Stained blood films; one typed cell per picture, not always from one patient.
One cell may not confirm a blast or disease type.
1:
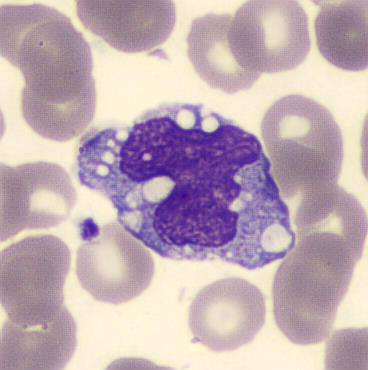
Monocyte.
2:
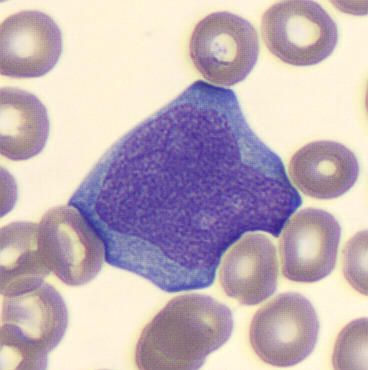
Monoblast.
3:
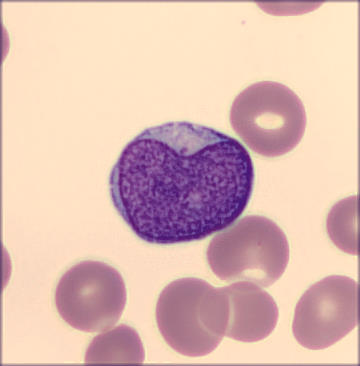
Lymphoblast.
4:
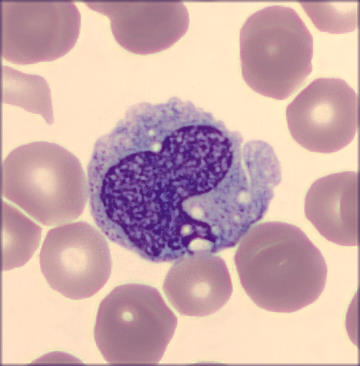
Monocyte.